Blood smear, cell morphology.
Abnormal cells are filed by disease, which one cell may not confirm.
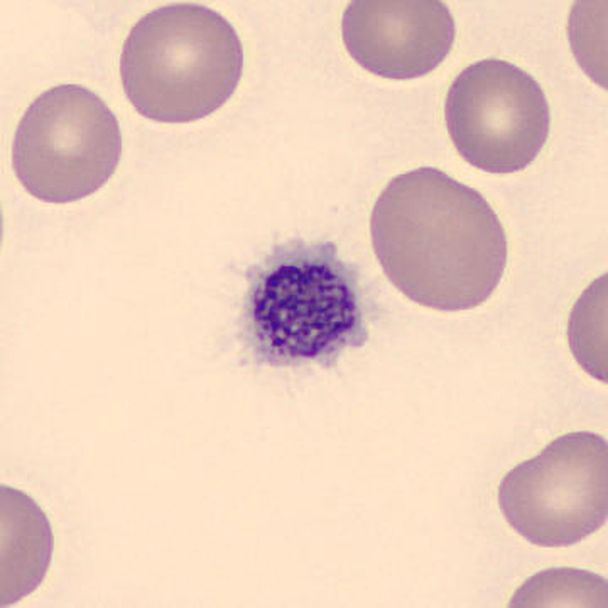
Classified as a giant platelet.